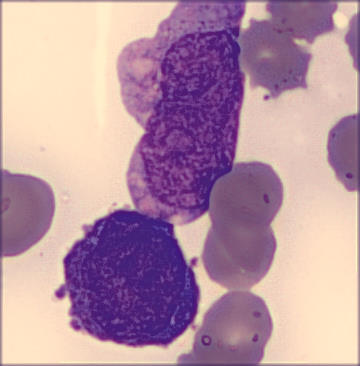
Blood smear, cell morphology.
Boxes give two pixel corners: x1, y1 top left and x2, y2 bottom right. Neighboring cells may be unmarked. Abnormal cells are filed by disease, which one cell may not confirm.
Acute promyelocytic leukemia (AML-M3) cell: x1=59 y1=207 x2=201 y2=350
Acute promyelocytic leukemia (AML-M3) cell: x1=120 y1=3 x2=245 y2=227